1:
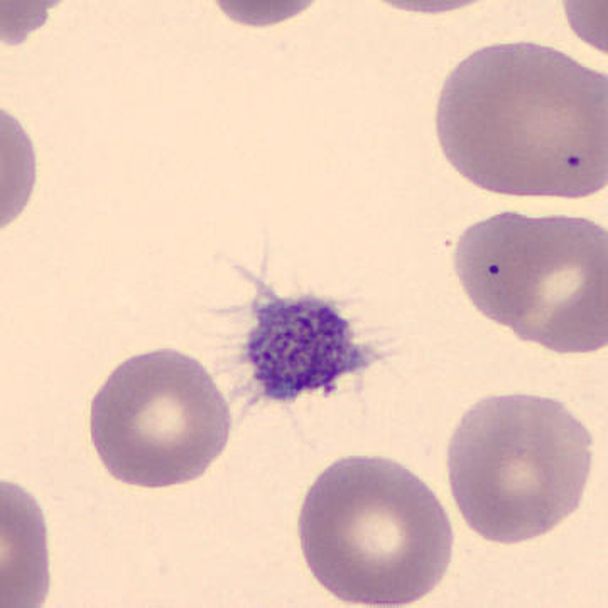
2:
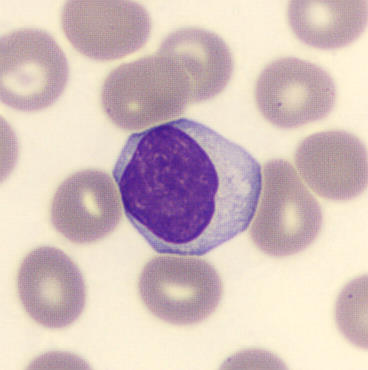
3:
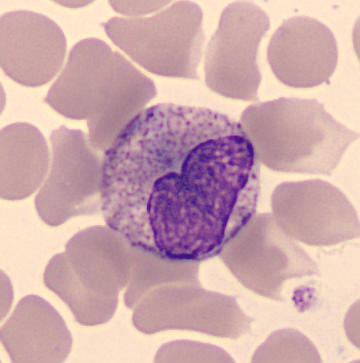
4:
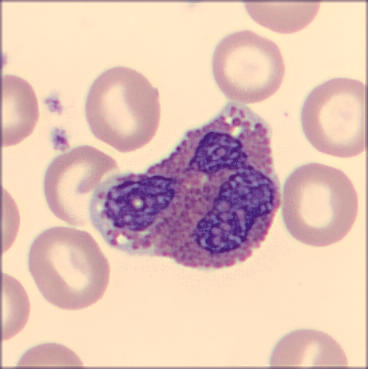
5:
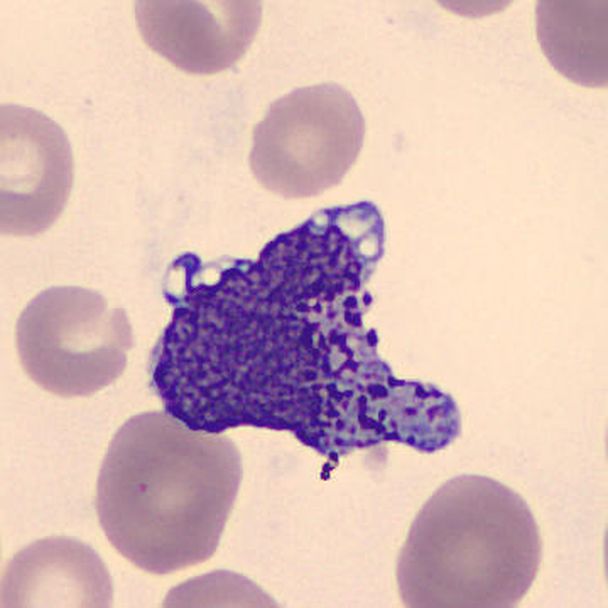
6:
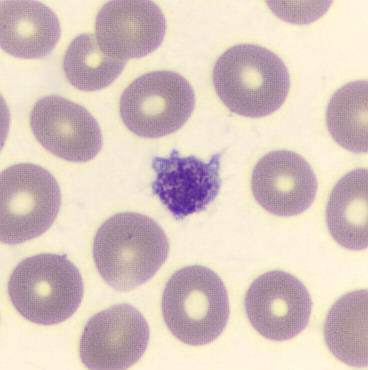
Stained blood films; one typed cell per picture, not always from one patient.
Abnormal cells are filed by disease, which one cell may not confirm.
1: giant platelet
2: hyperbasophilic/activated lymphocyte
3: metamyelocyte
4: eosinophil
5: myeloblast
6: giant platelet